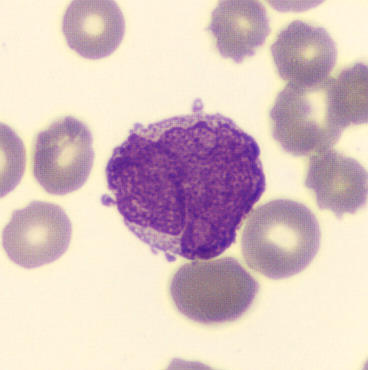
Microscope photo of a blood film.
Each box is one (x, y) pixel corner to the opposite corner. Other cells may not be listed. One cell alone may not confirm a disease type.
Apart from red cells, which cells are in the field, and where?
Acute promyelocytic leukemia (AML-M3) cell: (104, 103) to (267, 261)